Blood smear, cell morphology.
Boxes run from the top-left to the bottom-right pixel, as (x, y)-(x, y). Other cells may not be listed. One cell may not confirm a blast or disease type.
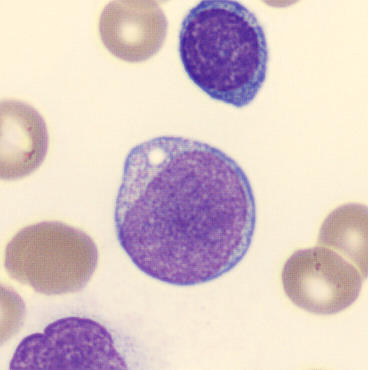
(111, 131)-(260, 290): monoblast
(179, 5)-(283, 104): lymphocyte